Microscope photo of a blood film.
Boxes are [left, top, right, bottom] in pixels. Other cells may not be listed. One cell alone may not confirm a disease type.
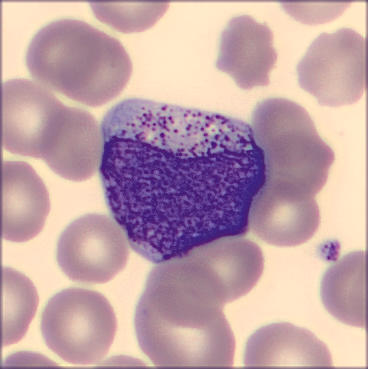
[97, 95, 268, 263]: myelocyte